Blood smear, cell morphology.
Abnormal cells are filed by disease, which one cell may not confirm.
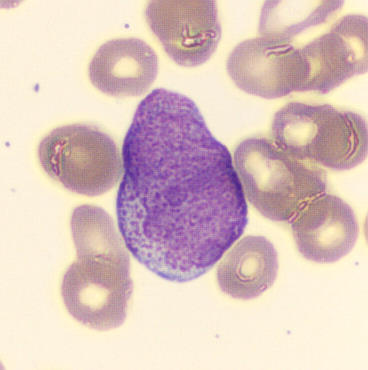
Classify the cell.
Acute promyelocytic leukemia (AML-M3) cell.